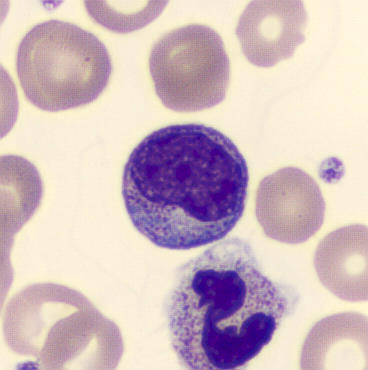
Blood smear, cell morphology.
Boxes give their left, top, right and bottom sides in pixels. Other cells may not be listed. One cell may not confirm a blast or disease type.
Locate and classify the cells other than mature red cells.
Metamyelocyte: left=120, top=120, right=253, bottom=252
Neutrophil: left=172, top=254, right=288, bottom=368